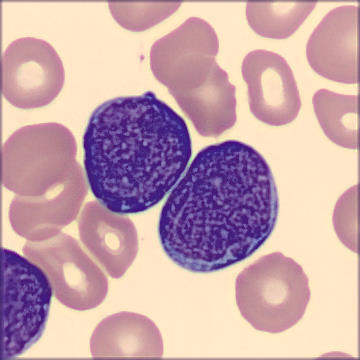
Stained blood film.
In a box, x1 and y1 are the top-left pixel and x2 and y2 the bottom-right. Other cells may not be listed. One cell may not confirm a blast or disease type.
Undifferentiated blast: x1=81 y1=92 x2=192 y2=214
Undifferentiated blast: x1=158 y1=138 x2=281 y2=273